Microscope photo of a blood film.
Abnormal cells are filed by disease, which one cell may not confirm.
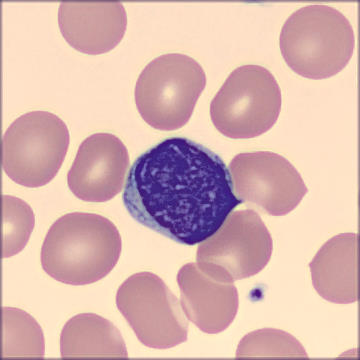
This is a chronic lymphocytic leukemia cell.